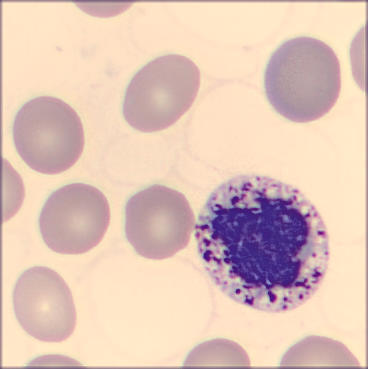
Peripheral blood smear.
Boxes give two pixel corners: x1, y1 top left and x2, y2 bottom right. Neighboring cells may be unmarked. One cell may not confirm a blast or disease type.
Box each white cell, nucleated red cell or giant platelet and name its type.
Basophil: x1=194 y1=172 x2=332 y2=316